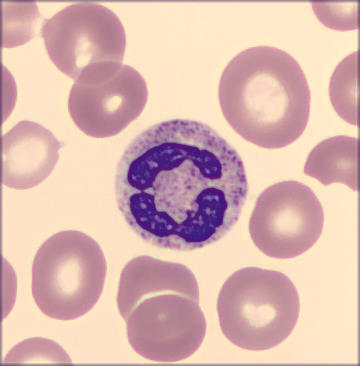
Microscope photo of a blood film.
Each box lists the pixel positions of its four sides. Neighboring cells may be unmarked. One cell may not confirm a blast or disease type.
left=113, top=117, right=249, bottom=254: neutrophil